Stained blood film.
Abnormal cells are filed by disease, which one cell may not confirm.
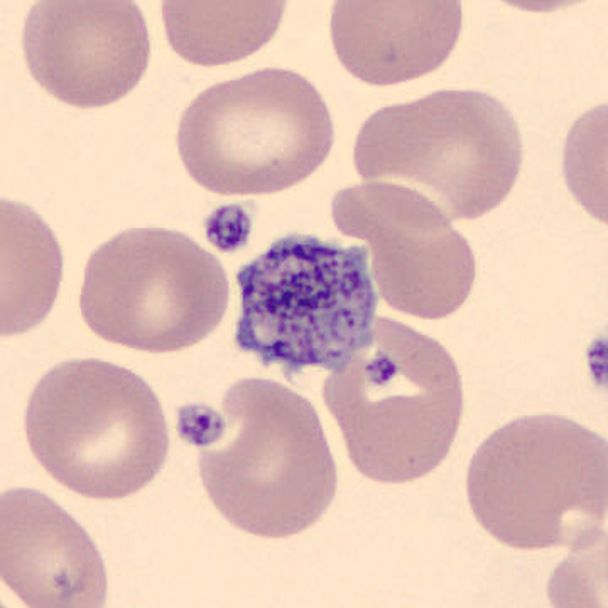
This is a giant platelet.